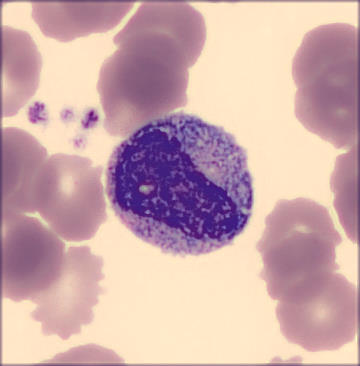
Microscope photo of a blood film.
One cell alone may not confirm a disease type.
Metamyelocyte.